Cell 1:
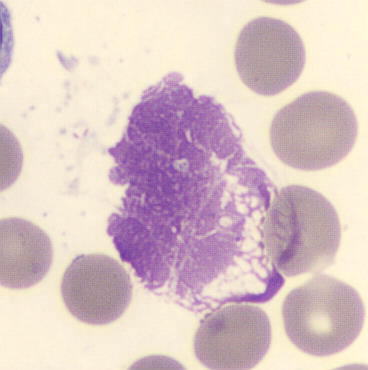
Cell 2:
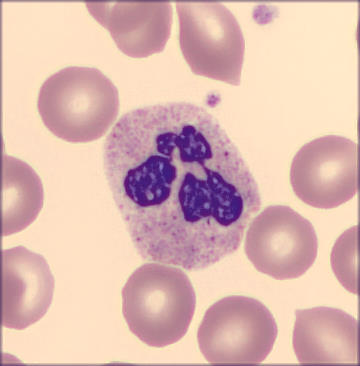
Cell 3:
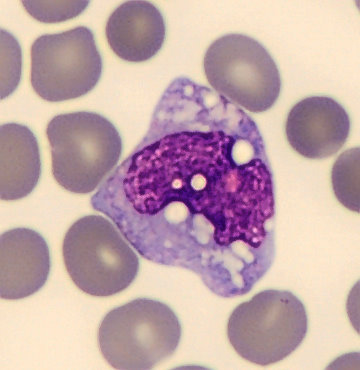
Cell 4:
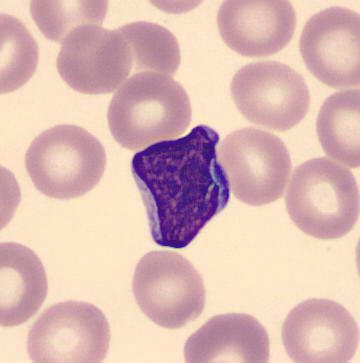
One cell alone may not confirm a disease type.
Stained blood films; one typed cell per picture, not always from one patient.
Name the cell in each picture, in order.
Cell 1: lysed cell
Cell 2: neutrophil
Cell 3: monocyte
Cell 4: chronic lymphocytic leukemia cell